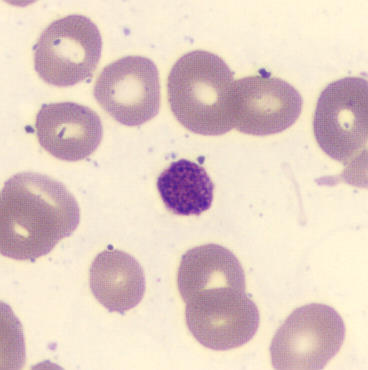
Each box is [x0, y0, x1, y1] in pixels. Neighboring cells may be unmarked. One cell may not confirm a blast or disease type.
Peripheral blood smear.
[154, 160, 217, 215]: giant platelet